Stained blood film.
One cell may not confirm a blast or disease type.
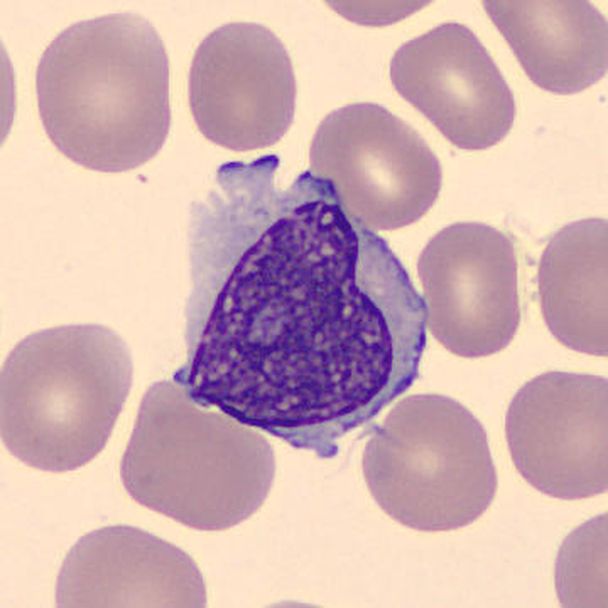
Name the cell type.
The cell is a hyperbasophilic/activated lymphocyte.